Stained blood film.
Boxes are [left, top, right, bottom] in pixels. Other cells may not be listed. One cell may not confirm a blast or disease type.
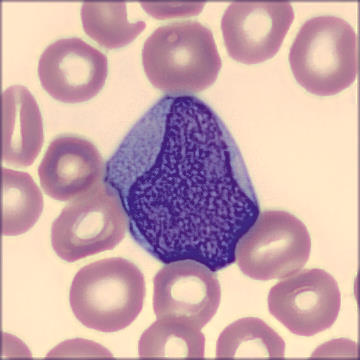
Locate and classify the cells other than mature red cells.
Myeloblast: [101, 91, 262, 273]